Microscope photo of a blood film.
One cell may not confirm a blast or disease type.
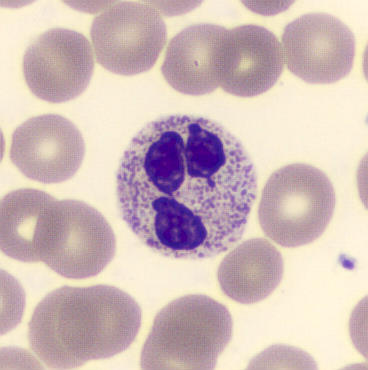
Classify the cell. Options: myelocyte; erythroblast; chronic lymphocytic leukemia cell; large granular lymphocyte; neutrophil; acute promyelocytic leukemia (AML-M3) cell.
Neutrophil.